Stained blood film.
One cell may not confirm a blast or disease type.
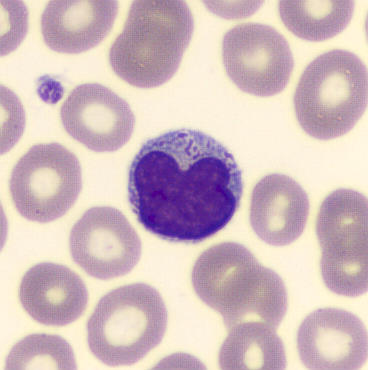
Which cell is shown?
Large granular lymphocyte.